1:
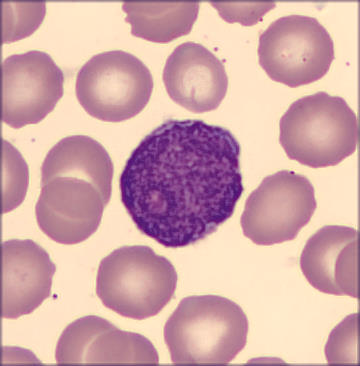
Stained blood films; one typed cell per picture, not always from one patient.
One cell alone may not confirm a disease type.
Mantle cell lymphoma cell.
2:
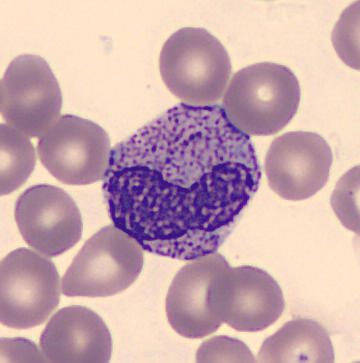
Metamyelocyte.
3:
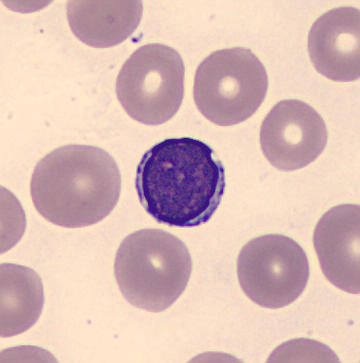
Chronic lymphocytic leukemia cell.